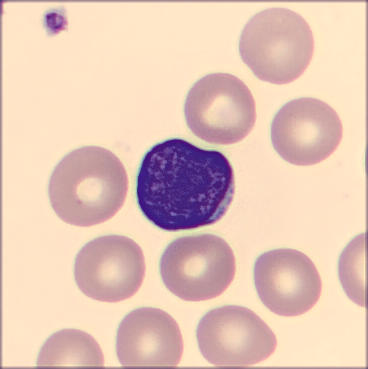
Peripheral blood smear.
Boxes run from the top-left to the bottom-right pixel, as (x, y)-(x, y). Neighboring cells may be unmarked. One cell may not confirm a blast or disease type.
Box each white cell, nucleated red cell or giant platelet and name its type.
Chronic lymphocytic leukemia cell: (133, 134)-(235, 231)